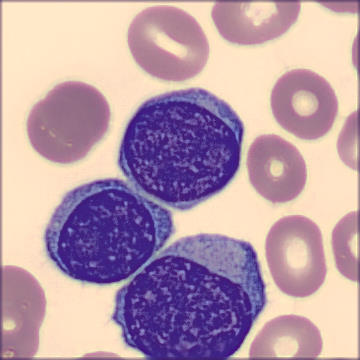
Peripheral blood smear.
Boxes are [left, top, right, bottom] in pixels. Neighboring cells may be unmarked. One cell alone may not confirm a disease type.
Lymphocyte: [43, 174, 173, 286]
Lymphocyte: [117, 85, 246, 211]